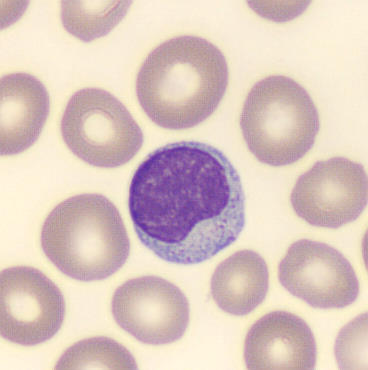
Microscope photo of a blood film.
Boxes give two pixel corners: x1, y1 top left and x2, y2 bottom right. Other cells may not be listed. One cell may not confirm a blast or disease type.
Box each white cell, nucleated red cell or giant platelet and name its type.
Large granular lymphocyte: x1=125 y1=137 x2=249 y2=267